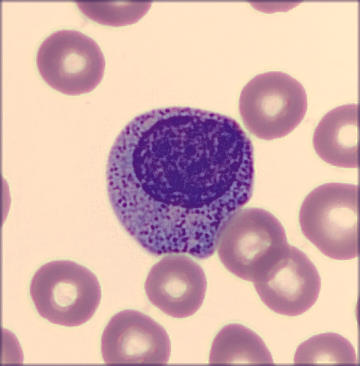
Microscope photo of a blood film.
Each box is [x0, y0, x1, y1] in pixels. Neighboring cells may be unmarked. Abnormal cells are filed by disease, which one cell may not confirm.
Myelocyte: [103, 103, 255, 258]